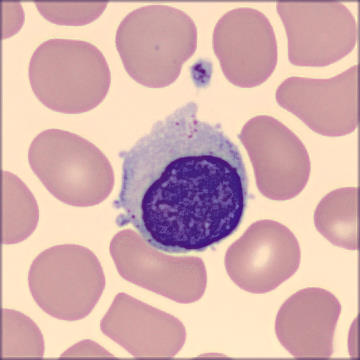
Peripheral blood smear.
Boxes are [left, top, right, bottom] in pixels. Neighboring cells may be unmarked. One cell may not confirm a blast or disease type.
[118, 105, 250, 255]: large granular lymphocyte